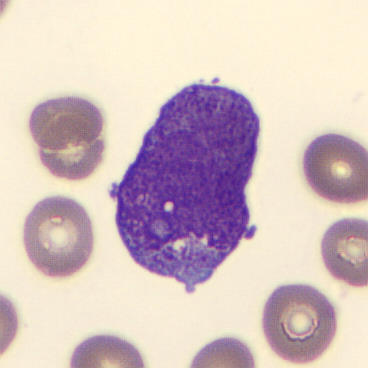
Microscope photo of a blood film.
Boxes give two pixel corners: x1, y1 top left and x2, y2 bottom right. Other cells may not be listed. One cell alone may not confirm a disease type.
x1=108 y1=78 x2=263 y2=292: acute promyelocytic leukemia (AML-M3) cell